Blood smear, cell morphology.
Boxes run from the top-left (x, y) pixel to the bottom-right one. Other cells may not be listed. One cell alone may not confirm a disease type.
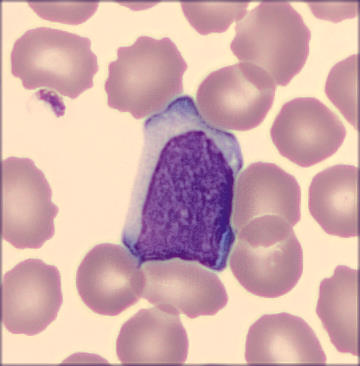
(120, 96) to (244, 275): hyperbasophilic/activated lymphocyte